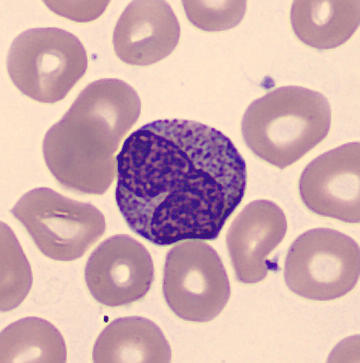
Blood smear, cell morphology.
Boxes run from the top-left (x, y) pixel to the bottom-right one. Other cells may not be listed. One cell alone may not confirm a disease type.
Metamyelocyte: (113, 114) to (246, 248)